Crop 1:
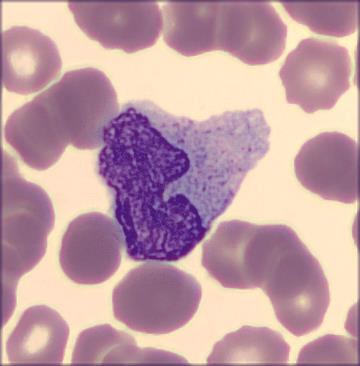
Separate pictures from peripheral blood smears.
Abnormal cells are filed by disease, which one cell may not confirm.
Monocyte.
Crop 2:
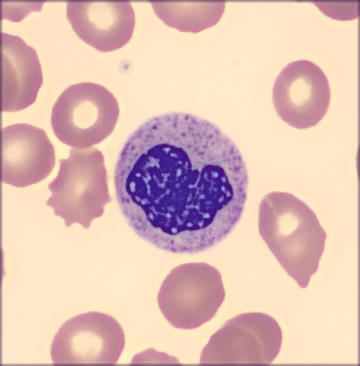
Neutrophil.
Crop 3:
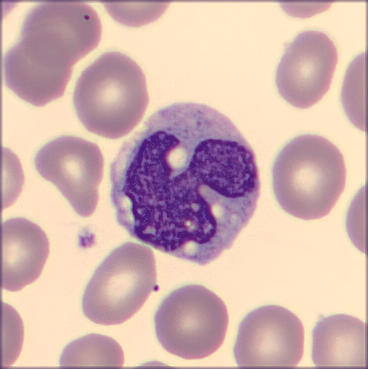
Monocyte.
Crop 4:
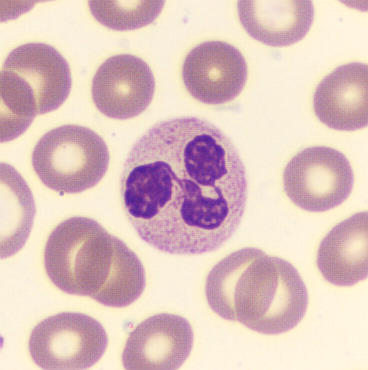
Neutrophil.